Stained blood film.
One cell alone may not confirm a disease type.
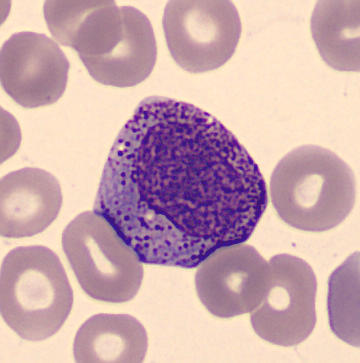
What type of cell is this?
Promyelocyte.